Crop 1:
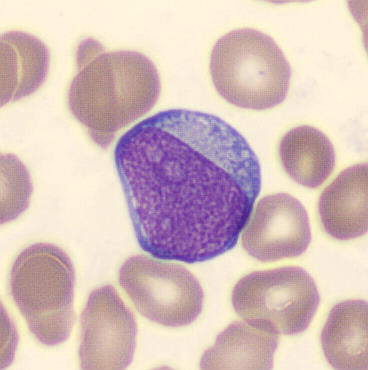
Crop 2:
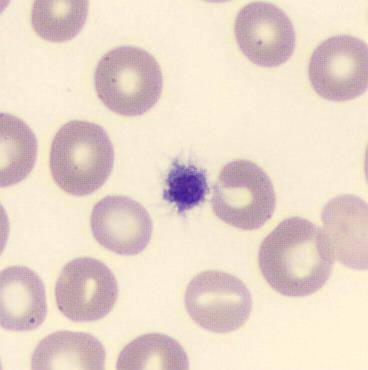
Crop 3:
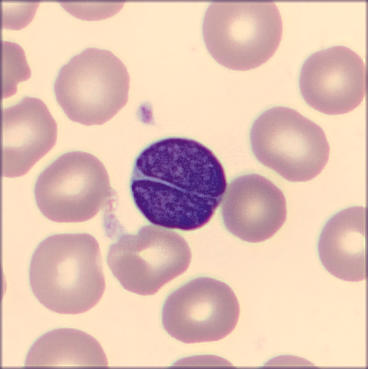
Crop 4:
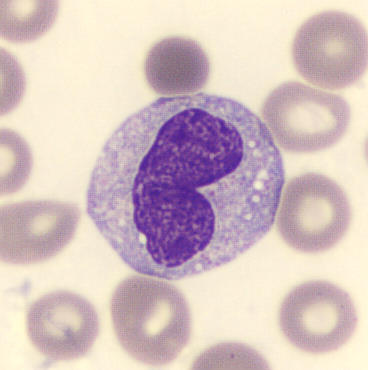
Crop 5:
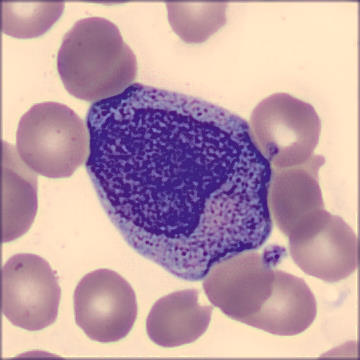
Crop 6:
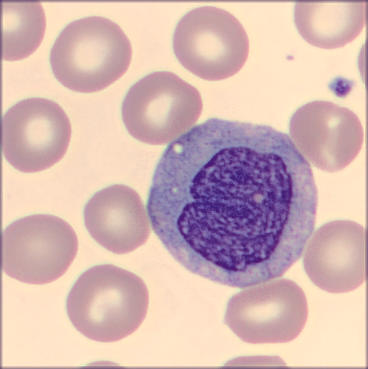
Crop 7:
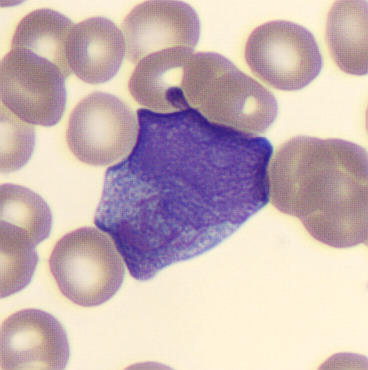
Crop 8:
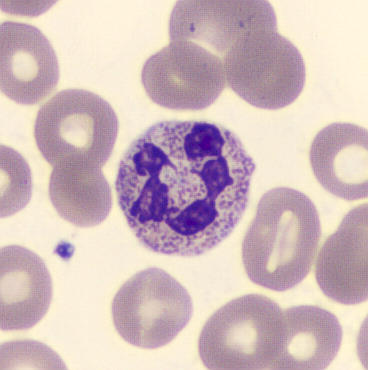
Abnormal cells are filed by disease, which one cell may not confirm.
Stained blood films; one typed cell per picture, not always from one patient.
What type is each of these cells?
Crop 1: myeloblast
Crop 2: giant platelet
Crop 3: follicular lymphoma cell
Crop 4: monocyte
Crop 5: acute promyelocytic leukemia (AML-M3) cell
Crop 6: monocyte
Crop 7: acute promyelocytic leukemia (AML-M3) cell
Crop 8: neutrophil